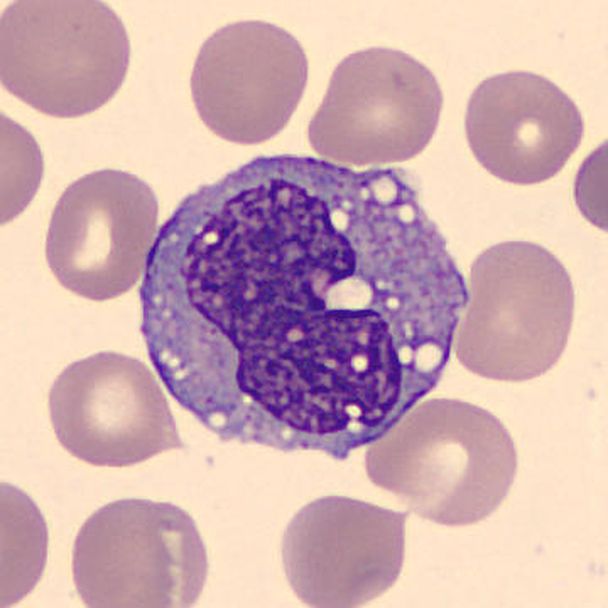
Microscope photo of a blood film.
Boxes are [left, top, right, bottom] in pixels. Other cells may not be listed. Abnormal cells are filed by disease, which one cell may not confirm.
Monoblast: [138, 146, 463, 459]